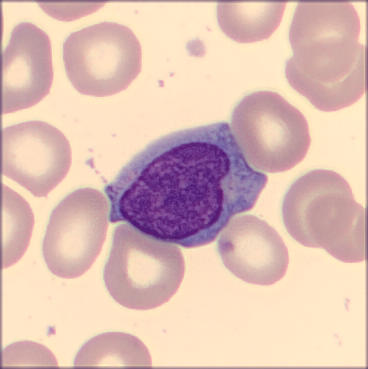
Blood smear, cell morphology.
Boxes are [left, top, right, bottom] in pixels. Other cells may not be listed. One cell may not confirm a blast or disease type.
Hyperbasophilic/activated lymphocyte: [105, 121, 266, 250]